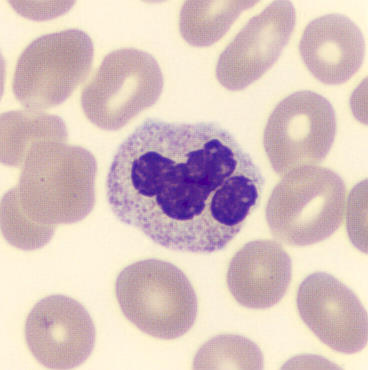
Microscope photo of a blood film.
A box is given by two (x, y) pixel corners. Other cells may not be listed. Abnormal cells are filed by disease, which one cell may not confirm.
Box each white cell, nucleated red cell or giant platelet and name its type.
Neutrophil: (102, 116)-(261, 257)